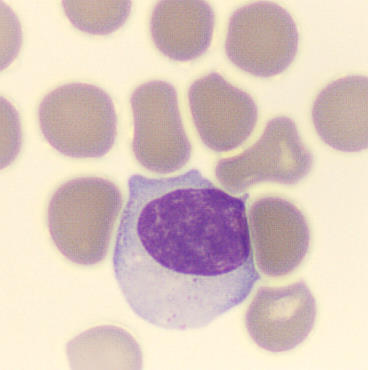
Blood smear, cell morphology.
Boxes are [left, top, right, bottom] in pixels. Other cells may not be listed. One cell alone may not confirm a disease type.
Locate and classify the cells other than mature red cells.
Large granular lymphocyte: [109, 166, 261, 332]